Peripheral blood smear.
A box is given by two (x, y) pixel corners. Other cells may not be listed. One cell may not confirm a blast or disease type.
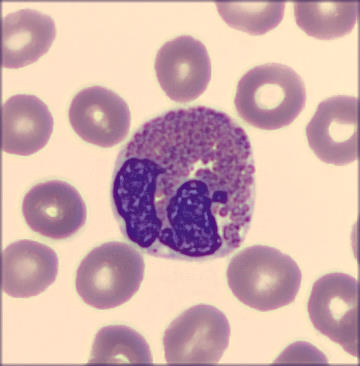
(109, 105)-(257, 263): eosinophil